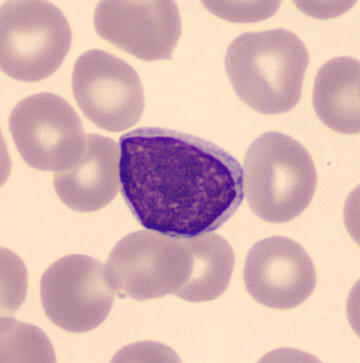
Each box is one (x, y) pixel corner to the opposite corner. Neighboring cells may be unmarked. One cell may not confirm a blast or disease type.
Blood smear, cell morphology.
Chronic lymphocytic leukemia cell: (119, 123) to (244, 238)